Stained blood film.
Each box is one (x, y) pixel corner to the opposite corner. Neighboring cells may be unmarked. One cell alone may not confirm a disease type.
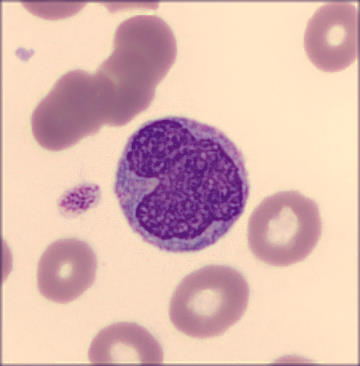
Monocyte: (112, 114) to (251, 257)